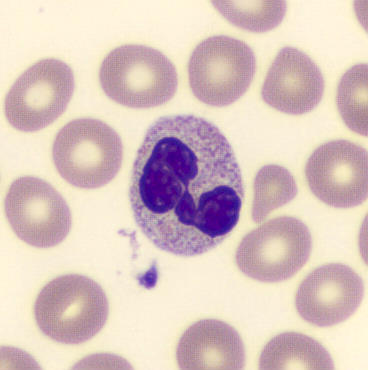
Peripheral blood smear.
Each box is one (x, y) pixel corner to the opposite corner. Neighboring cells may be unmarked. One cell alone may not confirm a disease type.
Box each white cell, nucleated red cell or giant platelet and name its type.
Neutrophil: (127, 111) to (245, 258)